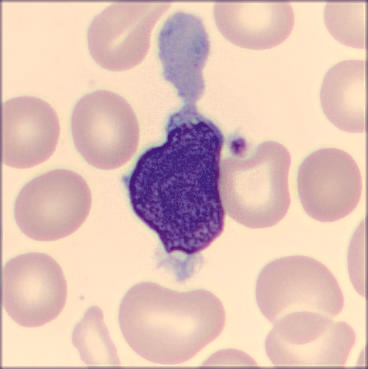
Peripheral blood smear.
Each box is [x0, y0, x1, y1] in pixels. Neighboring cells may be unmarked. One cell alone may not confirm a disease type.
Sézary cell: [123, 106, 226, 282]